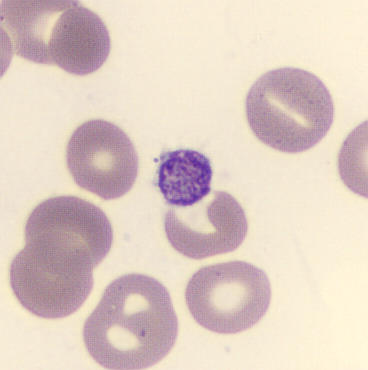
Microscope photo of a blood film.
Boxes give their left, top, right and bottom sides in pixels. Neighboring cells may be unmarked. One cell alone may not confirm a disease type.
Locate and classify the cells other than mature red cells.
Giant platelet: left=141, top=135, right=231, bottom=219